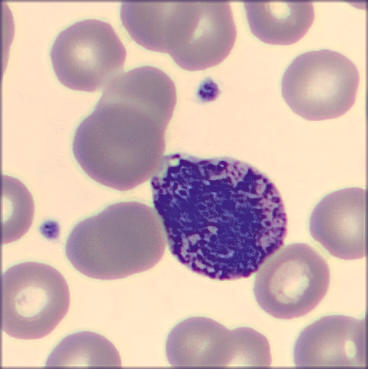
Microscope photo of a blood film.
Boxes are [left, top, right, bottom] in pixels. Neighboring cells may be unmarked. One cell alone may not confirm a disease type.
Basophil: [151, 151, 286, 282]